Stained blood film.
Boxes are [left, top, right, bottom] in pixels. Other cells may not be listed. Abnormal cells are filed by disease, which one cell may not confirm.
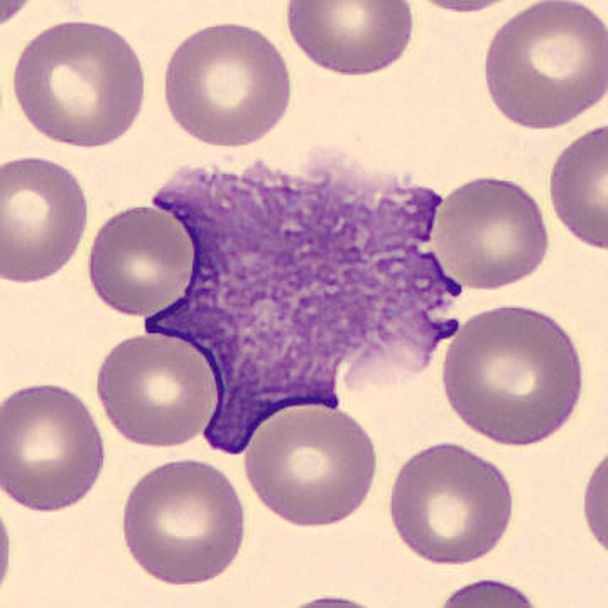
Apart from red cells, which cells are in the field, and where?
Lysed cell: [143, 150, 459, 456]